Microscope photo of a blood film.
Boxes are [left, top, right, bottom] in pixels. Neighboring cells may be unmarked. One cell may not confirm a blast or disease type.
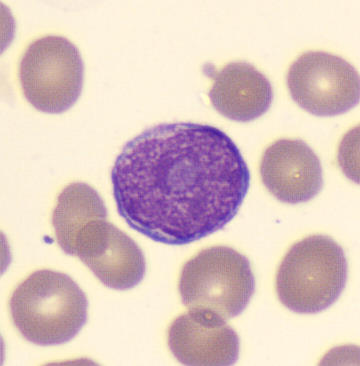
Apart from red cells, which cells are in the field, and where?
Mantle cell lymphoma cell: [108, 115, 251, 248]